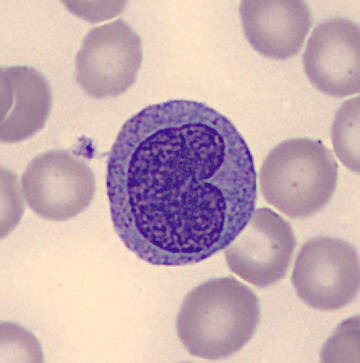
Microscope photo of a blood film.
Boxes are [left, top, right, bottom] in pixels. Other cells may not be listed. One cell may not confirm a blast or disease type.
[104, 98, 257, 267]: monoblast